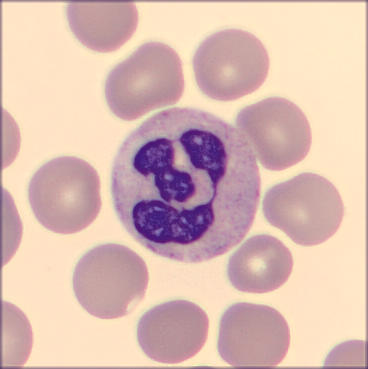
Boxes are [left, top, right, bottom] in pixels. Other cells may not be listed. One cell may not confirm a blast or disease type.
Blood smear, cell morphology.
[109, 106, 260, 264]: neutrophil